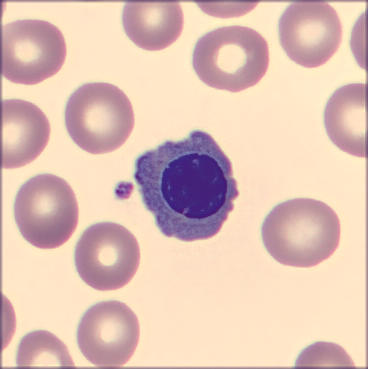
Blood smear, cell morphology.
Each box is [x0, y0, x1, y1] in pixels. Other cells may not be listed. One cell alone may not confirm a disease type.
Erythroblast: [133, 127, 238, 241]